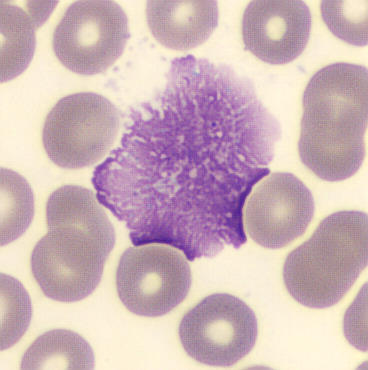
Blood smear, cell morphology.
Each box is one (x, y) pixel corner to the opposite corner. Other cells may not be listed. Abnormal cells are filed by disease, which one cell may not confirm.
Lysed cell: (92, 52) to (275, 263)